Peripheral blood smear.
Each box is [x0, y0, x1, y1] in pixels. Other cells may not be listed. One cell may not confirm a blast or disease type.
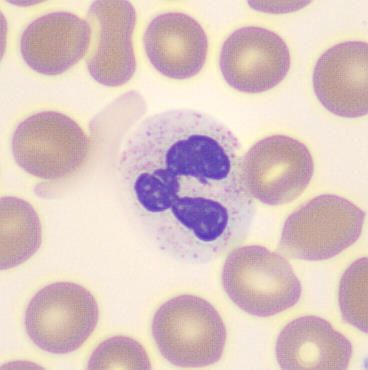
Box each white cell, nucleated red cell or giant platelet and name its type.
Neutrophil: [115, 108, 256, 265]